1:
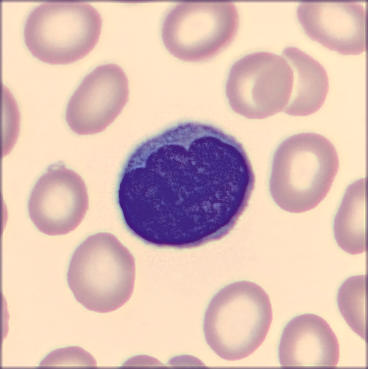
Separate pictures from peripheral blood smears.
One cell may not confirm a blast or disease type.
Sézary cell.
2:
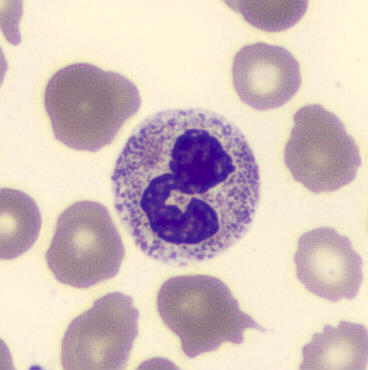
Neutrophil.
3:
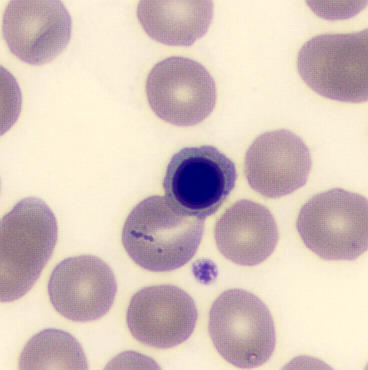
Erythroblast.
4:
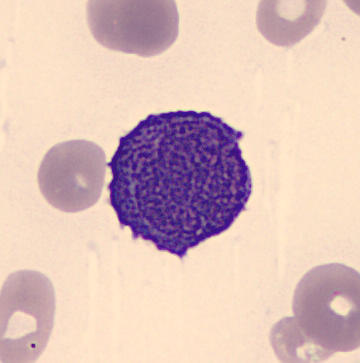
Acute promyelocytic leukemia (AML-M3) cell.